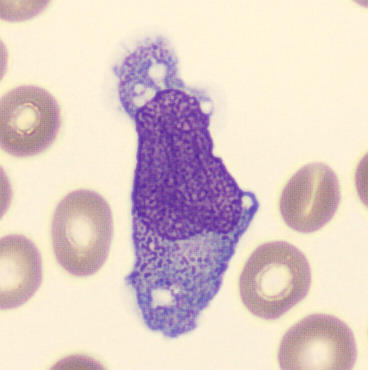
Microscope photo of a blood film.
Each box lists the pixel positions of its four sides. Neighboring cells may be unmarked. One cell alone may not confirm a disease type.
left=120, top=78, right=259, bottom=345: monoblast